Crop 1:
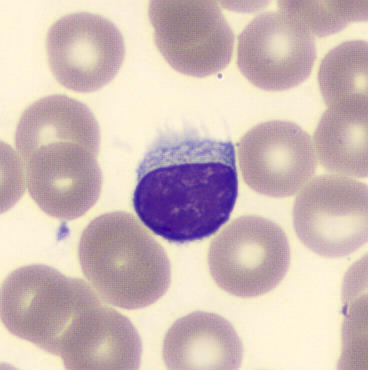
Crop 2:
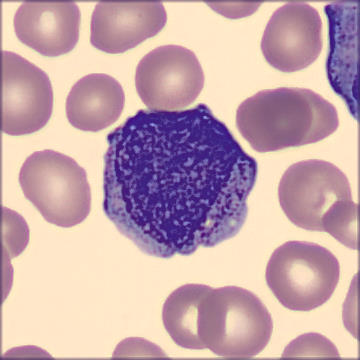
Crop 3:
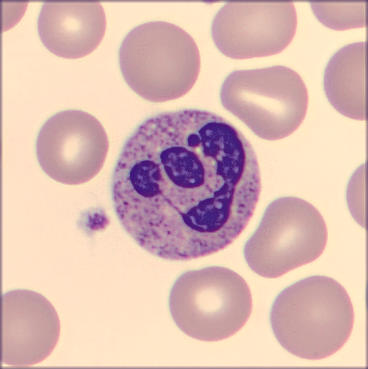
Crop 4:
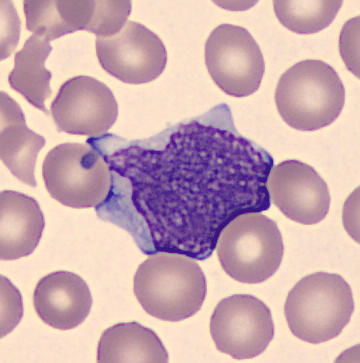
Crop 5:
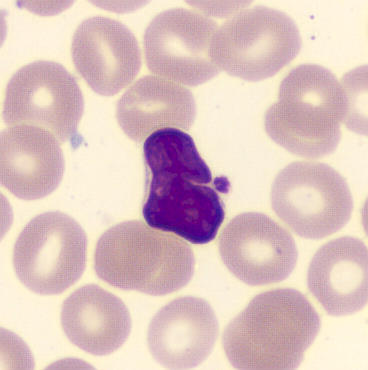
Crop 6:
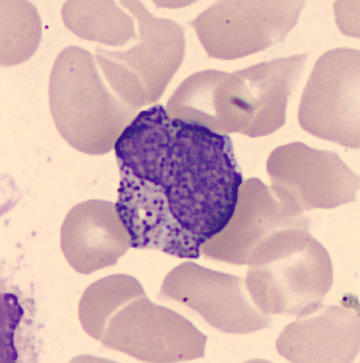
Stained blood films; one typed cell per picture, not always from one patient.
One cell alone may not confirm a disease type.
Crop 1: lymphocyte
Crop 2: acute promyelocytic leukemia (AML-M3) cell
Crop 3: neutrophil
Crop 4: lymphoblast
Crop 5: follicular lymphoma cell
Crop 6: myelocyte